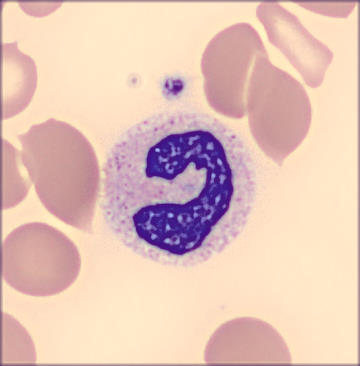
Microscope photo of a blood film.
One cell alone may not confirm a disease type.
Neutrophil.